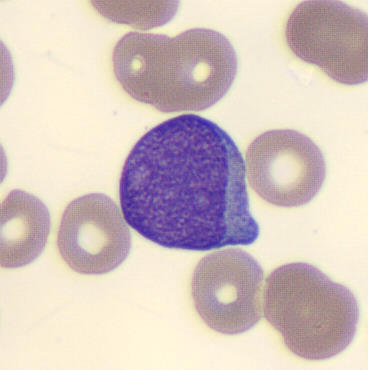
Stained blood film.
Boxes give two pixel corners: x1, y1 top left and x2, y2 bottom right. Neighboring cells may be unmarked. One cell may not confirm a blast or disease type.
Myeloblast: x1=115 y1=112 x2=261 y2=253